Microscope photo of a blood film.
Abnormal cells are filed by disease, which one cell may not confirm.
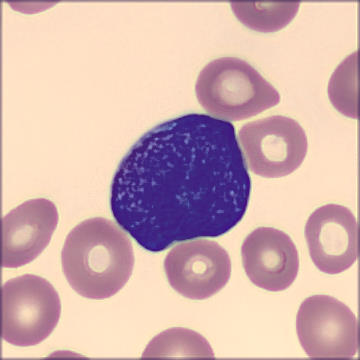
Undifferentiated blast.